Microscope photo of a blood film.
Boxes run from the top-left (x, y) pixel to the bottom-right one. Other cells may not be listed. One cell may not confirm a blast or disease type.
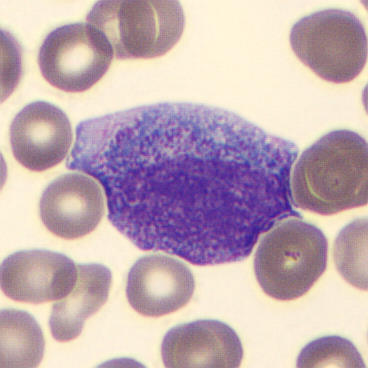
Promyelocyte: (71, 93) to (302, 269)